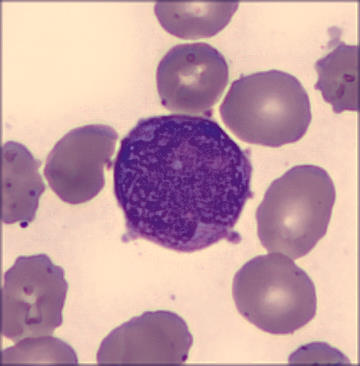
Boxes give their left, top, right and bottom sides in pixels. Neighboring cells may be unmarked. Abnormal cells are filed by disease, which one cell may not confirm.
Peripheral blood smear.
Acute promyelocytic leukemia (AML-M3) cell: left=111, top=112, right=253, bottom=255